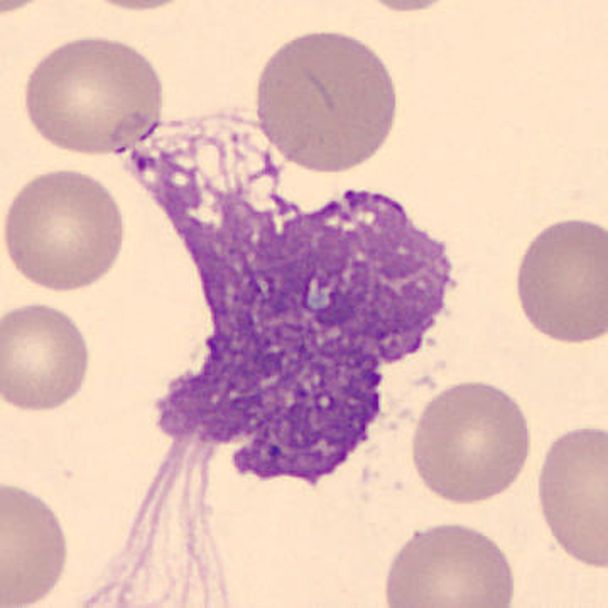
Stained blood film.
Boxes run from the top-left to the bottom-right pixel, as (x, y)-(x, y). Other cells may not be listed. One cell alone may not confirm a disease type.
Lysed cell: (124, 107)-(448, 474)